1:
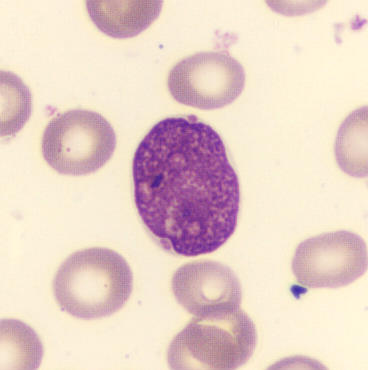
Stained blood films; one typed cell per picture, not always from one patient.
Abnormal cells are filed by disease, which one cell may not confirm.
Lymphoblast.
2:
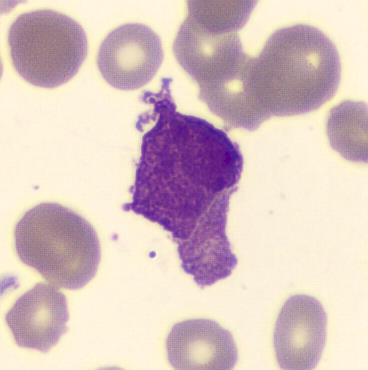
Acute promyelocytic leukemia (AML-M3) cell.